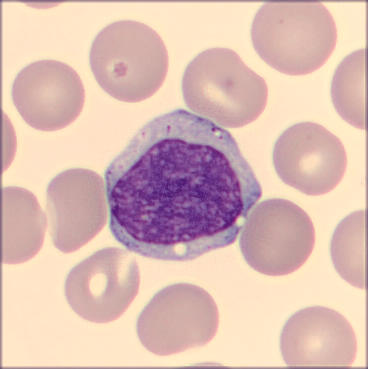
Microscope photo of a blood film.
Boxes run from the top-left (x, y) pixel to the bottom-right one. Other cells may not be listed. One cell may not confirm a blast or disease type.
Large granular lymphocyte: (103, 107) to (259, 263)